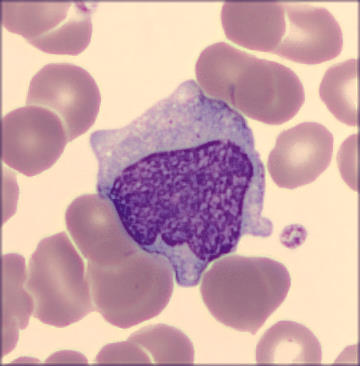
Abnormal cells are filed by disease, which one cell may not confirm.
Peripheral blood smear.
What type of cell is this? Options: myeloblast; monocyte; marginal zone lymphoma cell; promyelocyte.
This is a monocyte.